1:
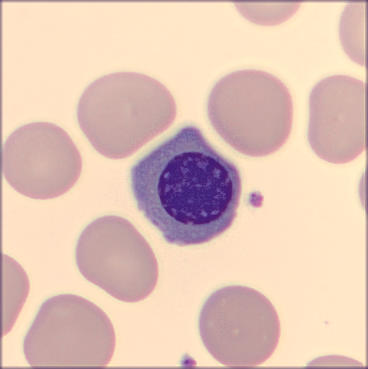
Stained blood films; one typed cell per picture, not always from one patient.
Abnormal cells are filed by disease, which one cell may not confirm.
Erythroblast.
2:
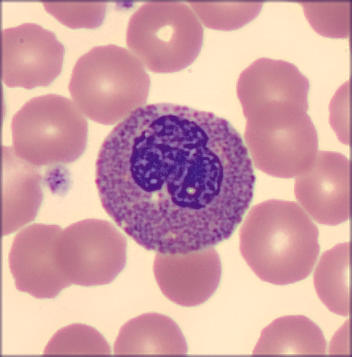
Eosinophil.
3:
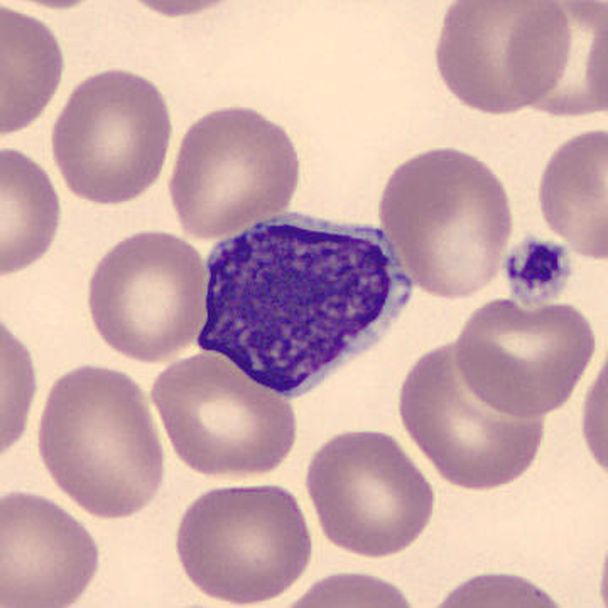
Chronic lymphocytic leukemia cell.
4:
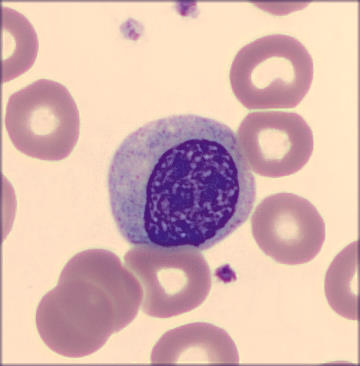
Myelocyte.